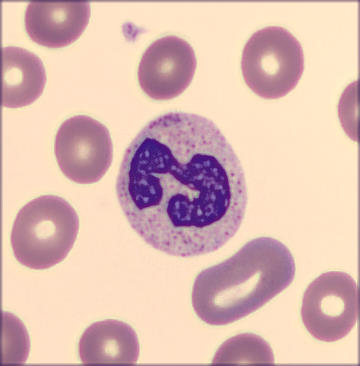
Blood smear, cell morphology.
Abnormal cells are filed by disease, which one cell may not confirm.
The cell is a neutrophil.